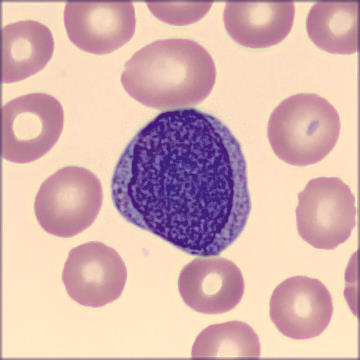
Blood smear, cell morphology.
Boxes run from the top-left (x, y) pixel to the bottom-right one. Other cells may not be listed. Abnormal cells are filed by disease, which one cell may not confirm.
Acute promyelocytic leukemia (AML-M3) cell: (110, 106) to (252, 257)